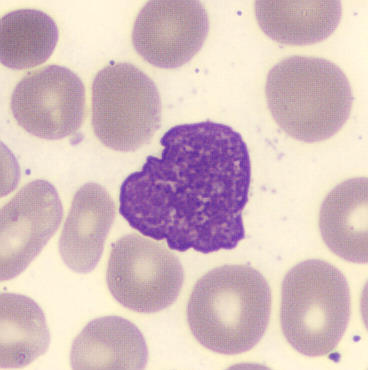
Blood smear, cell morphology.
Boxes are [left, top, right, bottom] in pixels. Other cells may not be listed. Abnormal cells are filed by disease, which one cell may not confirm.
[118, 118, 256, 257]: lysed cell